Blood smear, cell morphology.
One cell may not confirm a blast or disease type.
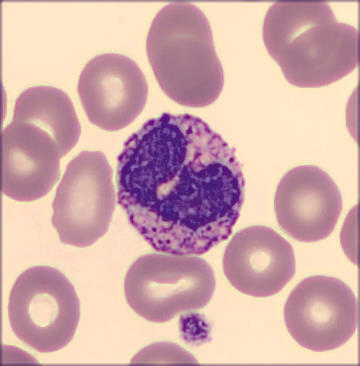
Basophil.